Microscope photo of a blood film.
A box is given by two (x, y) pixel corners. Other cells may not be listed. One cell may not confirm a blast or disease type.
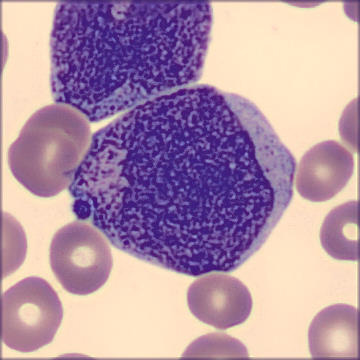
Acute promyelocytic leukemia (AML-M3) cell: (14, 0)-(234, 92)
Acute promyelocytic leukemia (AML-M3) cell: (72, 83)-(295, 279)